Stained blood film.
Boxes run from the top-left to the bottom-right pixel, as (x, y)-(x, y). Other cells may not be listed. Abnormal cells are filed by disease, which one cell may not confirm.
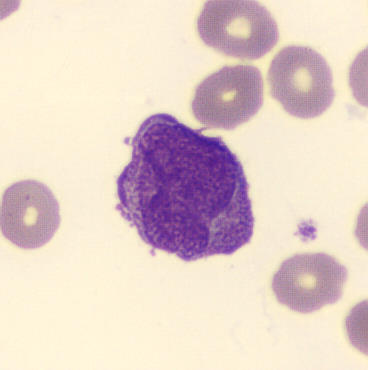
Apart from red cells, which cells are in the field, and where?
Acute promyelocytic leukemia (AML-M3) cell: (114, 111)-(257, 263)